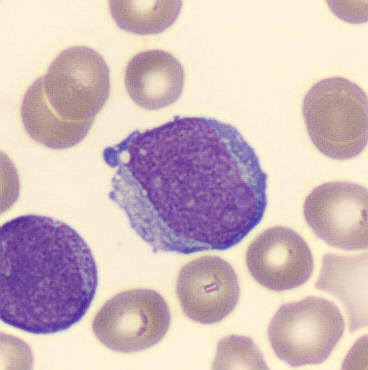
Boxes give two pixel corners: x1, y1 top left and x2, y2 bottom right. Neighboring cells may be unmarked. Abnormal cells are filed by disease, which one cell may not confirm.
Blood smear, cell morphology.
x1=0 y1=210 x2=101 y2=335: undifferentiated blast
x1=102 y1=114 x2=271 y2=259: undifferentiated blast